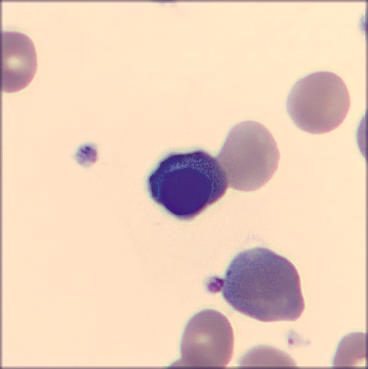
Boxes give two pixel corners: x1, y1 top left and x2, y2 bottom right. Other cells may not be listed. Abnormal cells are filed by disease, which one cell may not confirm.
Peripheral blood smear.
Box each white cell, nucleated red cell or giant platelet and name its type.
Erythroblast: x1=141 y1=146 x2=228 y2=220